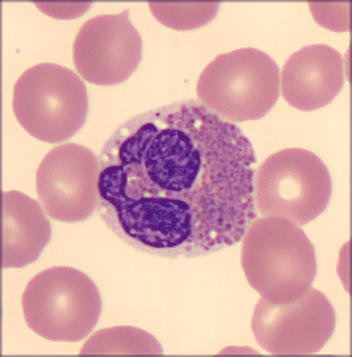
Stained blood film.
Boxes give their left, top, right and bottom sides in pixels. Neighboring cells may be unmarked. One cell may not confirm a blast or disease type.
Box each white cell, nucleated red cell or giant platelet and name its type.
Eosinophil: left=95, top=100, right=257, bottom=260